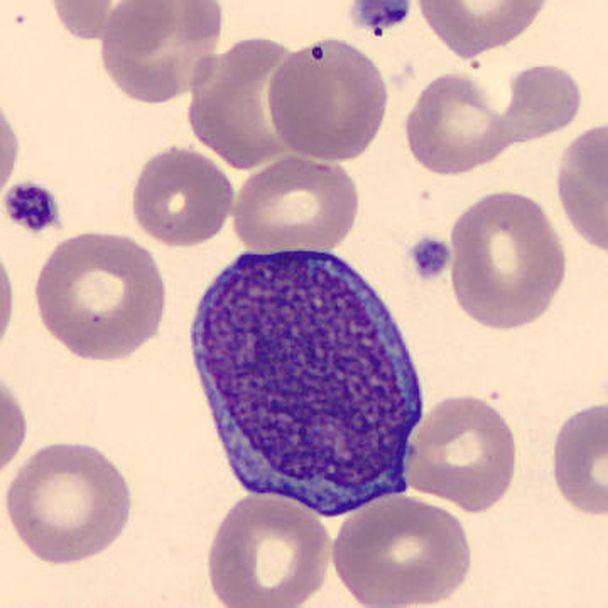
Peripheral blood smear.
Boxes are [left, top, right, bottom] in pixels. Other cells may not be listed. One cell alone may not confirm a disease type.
Myeloblast: [186, 249, 424, 520]